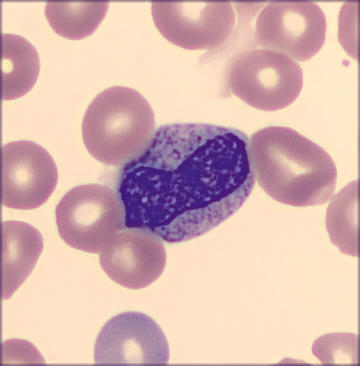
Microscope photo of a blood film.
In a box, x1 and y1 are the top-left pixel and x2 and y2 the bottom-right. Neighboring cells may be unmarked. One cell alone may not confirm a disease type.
Metamyelocyte: x1=115 y1=120 x2=256 y2=245